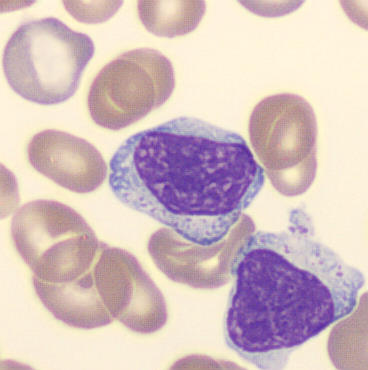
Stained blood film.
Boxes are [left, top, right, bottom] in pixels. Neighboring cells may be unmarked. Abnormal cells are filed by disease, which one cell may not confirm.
Hyperbasophilic/activated lymphocyte: [107, 112, 264, 241]